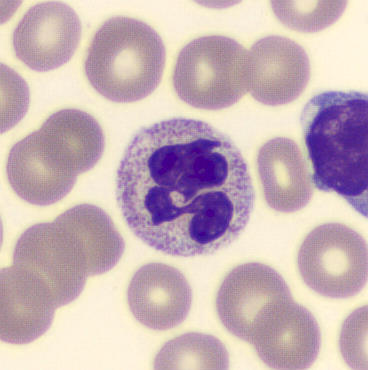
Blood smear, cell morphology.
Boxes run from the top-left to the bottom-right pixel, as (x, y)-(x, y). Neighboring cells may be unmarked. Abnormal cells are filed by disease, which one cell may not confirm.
(113, 116)-(258, 261): neutrophil